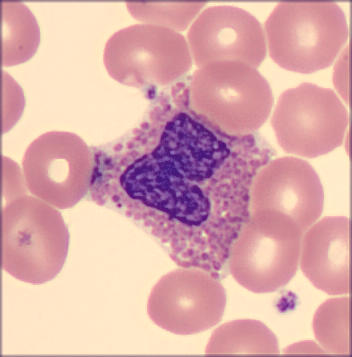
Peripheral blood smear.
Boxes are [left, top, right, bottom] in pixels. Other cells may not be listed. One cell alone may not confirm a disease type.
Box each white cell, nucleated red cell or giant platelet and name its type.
Eosinophil: [86, 85, 270, 276]